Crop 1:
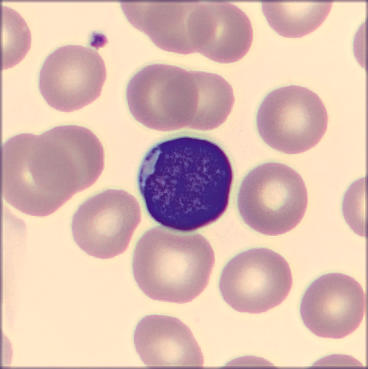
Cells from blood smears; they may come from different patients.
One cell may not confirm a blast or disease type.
Chronic lymphocytic leukemia cell.
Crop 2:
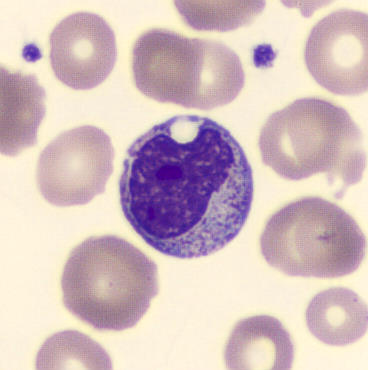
Metamyelocyte.
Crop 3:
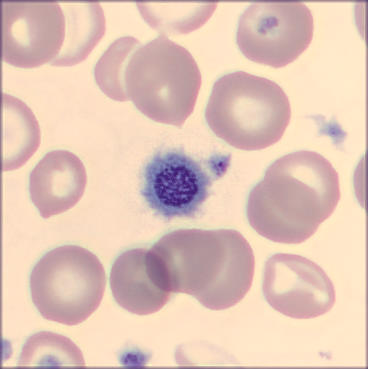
Giant platelet.
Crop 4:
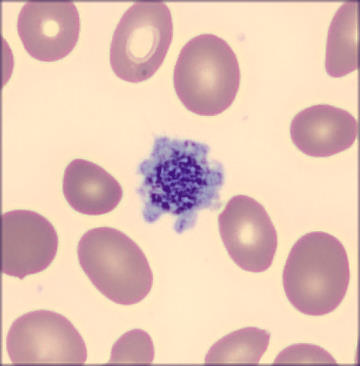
Giant platelet.
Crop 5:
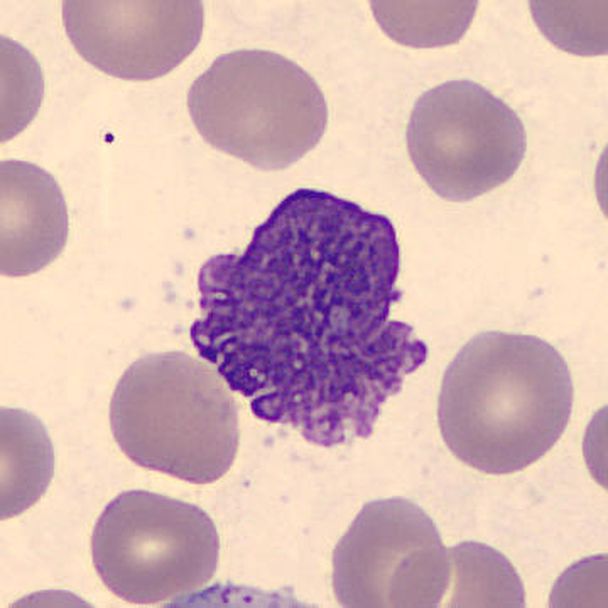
Lysed cell.
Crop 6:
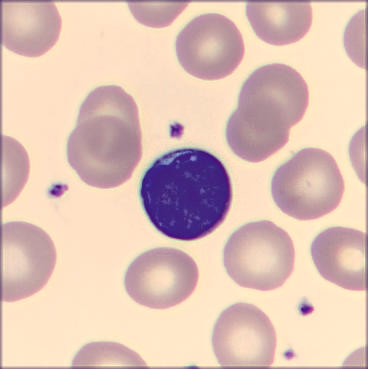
Chronic lymphocytic leukemia cell.